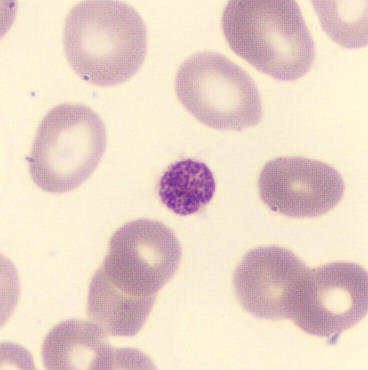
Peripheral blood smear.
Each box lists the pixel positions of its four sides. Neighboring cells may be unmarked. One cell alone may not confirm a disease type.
Giant platelet: left=158, top=147, right=233, bottom=212